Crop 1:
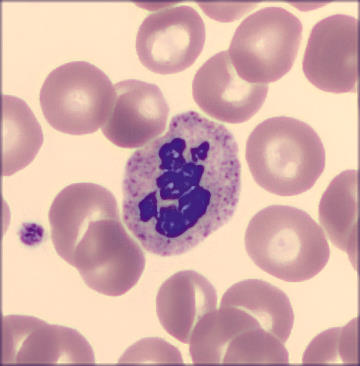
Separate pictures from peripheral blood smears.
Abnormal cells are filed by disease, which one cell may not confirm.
Neutrophil.
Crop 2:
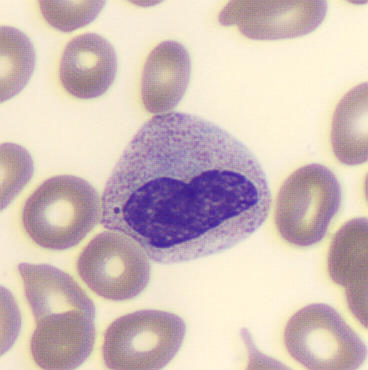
Metamyelocyte.